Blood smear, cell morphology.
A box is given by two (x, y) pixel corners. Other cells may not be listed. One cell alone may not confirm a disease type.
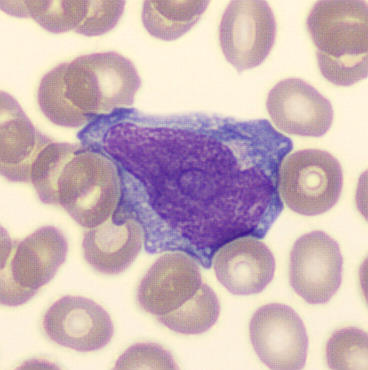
Monoblast: (81, 100)-(296, 270)